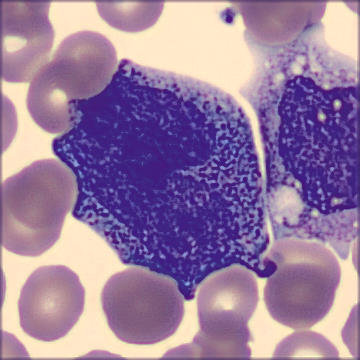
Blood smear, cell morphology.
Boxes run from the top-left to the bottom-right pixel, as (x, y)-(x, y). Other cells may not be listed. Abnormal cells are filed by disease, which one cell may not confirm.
Acute promyelocytic leukemia (AML-M3) cell: (53, 59)-(271, 296)